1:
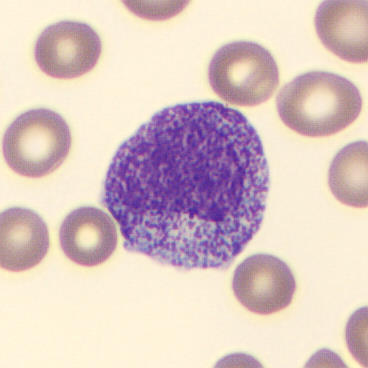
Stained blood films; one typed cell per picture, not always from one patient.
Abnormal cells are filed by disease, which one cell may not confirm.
Promyelocyte.
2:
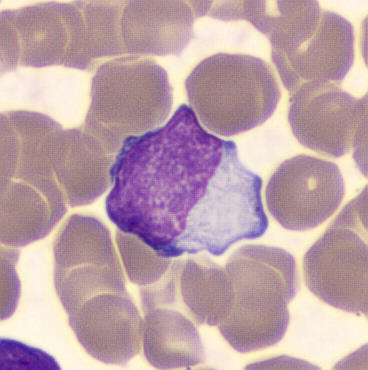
Hyperbasophilic/activated lymphocyte.
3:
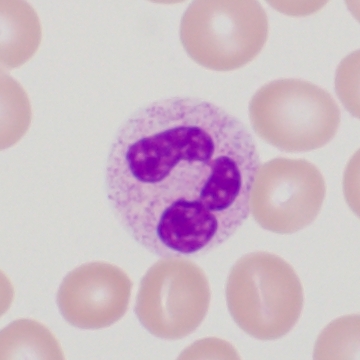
Neutrophil.